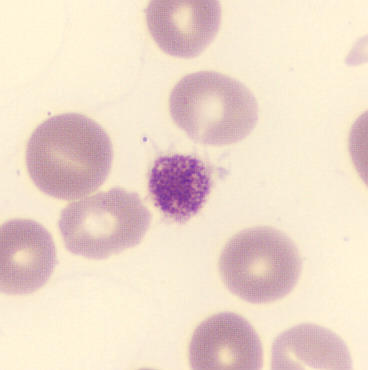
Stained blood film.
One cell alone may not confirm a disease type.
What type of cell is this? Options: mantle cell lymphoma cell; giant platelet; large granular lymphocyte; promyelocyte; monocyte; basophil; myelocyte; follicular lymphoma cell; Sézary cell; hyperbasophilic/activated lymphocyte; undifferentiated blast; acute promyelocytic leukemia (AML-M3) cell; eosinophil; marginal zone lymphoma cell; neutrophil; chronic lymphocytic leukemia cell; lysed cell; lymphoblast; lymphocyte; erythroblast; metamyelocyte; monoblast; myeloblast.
Giant platelet.